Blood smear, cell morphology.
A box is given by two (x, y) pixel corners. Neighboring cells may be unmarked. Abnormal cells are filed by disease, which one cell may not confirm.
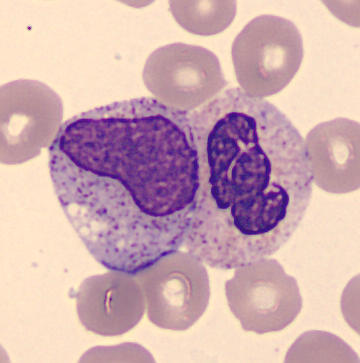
(46, 97)-(203, 273): myelocyte